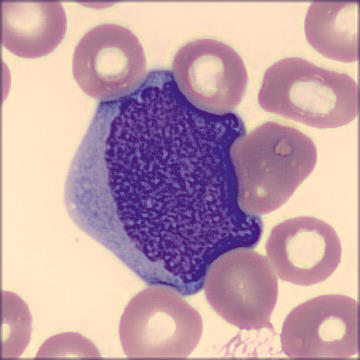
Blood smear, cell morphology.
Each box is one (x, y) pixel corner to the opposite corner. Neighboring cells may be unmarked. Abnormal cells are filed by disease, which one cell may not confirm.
Undifferentiated blast: (66, 66) to (257, 295)